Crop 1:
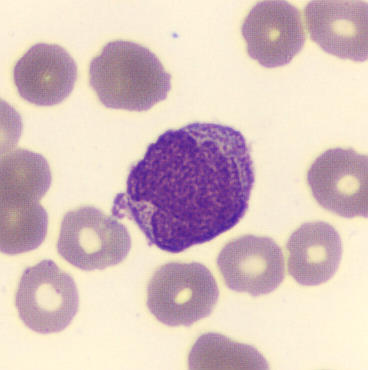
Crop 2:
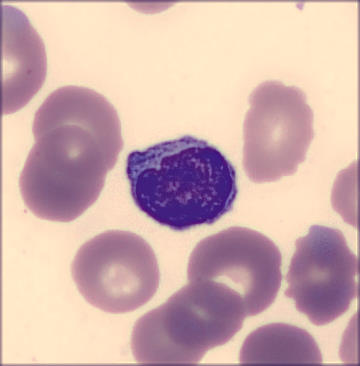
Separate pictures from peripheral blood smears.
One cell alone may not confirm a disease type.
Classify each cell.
Crop 1: acute promyelocytic leukemia (AML-M3) cell
Crop 2: follicular lymphoma cell